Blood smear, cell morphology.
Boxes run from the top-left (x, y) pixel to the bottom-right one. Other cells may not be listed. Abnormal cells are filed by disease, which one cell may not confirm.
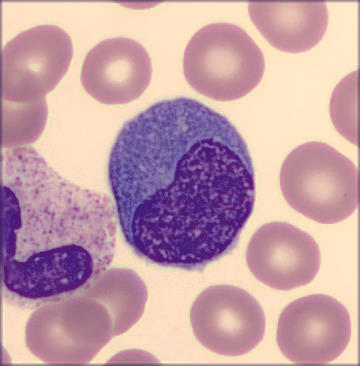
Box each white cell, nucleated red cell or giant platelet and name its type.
Neutrophil: (0, 144) to (116, 310)
Hyperbasophilic/activated lymphocyte: (104, 97) to (258, 272)